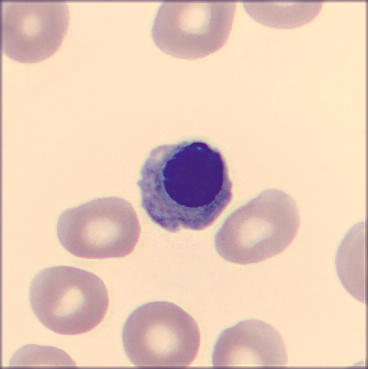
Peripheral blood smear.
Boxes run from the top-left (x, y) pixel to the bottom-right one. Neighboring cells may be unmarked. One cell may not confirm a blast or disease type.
Erythroblast: (137, 136) to (233, 230)